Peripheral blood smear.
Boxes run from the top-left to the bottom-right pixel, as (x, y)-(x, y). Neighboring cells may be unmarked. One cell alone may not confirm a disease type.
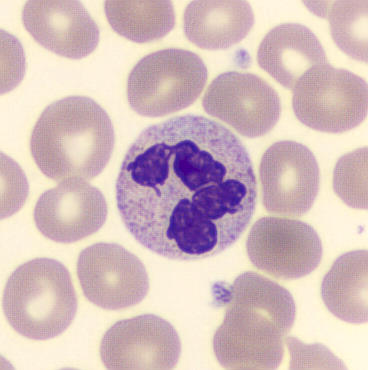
Neutrophil: (114, 113)-(260, 263)